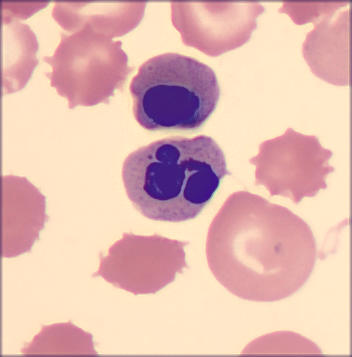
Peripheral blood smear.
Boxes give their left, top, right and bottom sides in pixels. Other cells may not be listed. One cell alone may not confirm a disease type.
Erythroblast: left=121, top=132, right=228, bottom=223
Erythroblast: left=129, top=52, right=221, bottom=131